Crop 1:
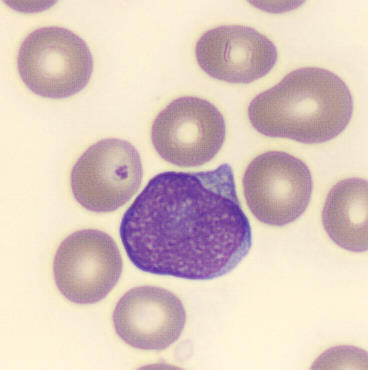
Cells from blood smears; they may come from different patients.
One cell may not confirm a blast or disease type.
Undifferentiated blast.
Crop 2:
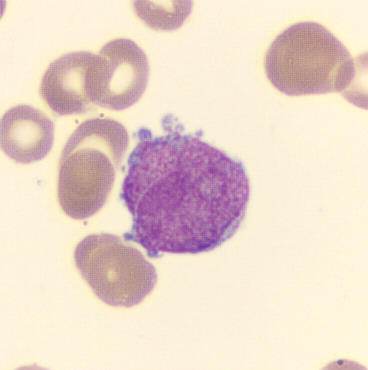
Acute promyelocytic leukemia (AML-M3) cell.
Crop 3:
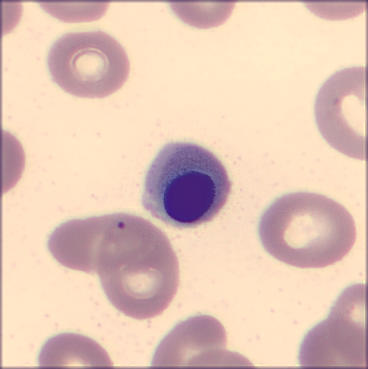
Erythroblast.
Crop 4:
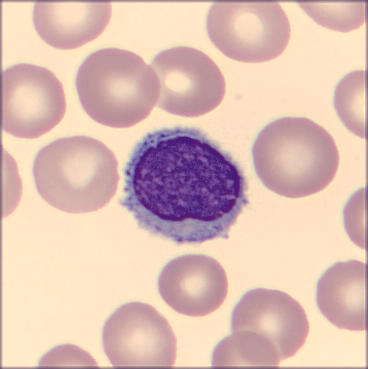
Lymphocyte.